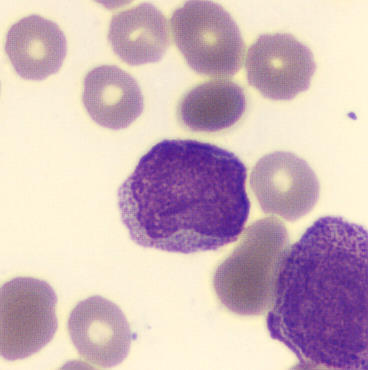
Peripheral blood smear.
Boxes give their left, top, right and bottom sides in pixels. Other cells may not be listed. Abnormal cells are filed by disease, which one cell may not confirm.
Acute promyelocytic leukemia (AML-M3) cell: left=116, top=135, right=251, bottom=257